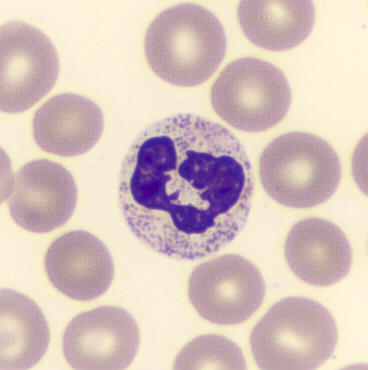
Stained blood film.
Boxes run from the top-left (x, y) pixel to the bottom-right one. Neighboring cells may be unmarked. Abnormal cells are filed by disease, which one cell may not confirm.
Neutrophil: (115, 110) to (256, 262)